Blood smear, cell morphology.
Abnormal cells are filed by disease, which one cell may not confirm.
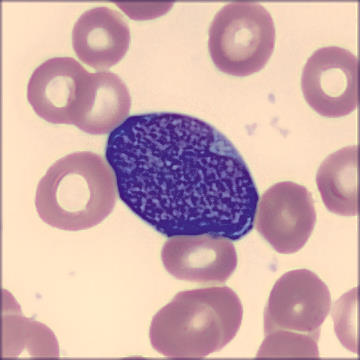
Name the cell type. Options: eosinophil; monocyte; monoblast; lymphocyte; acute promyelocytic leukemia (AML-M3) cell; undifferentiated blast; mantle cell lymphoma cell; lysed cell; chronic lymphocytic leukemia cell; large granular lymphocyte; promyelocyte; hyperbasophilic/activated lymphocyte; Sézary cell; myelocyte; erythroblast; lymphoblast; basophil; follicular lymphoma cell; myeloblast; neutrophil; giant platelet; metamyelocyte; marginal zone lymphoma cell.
The cell is an undifferentiated blast.